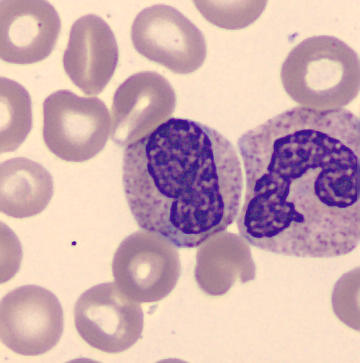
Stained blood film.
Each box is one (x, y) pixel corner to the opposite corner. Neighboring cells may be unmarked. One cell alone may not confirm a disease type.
(120, 116) to (243, 248): metamyelocyte